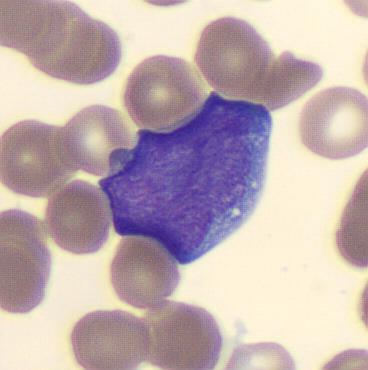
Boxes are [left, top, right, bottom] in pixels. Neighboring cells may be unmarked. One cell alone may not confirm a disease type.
Blood smear, cell morphology.
Undifferentiated blast: [98, 91, 279, 270]